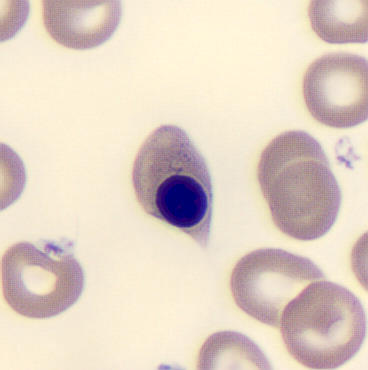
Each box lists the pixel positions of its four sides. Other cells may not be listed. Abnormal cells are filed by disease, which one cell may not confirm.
Blood smear, cell morphology.
Erythroblast: left=130, top=122, right=215, bottom=245